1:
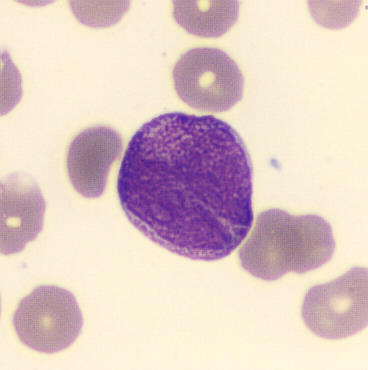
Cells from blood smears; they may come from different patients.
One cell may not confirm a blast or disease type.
Acute promyelocytic leukemia (AML-M3) cell.
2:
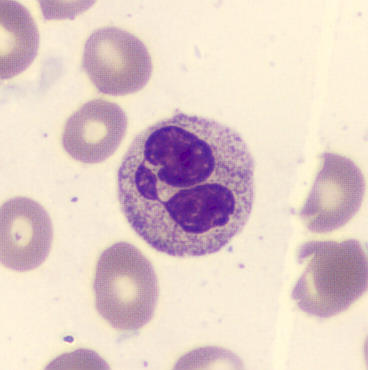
Neutrophil.
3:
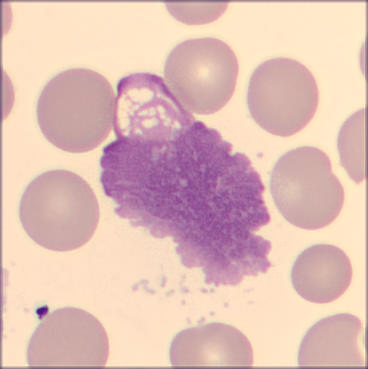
Lysed cell.